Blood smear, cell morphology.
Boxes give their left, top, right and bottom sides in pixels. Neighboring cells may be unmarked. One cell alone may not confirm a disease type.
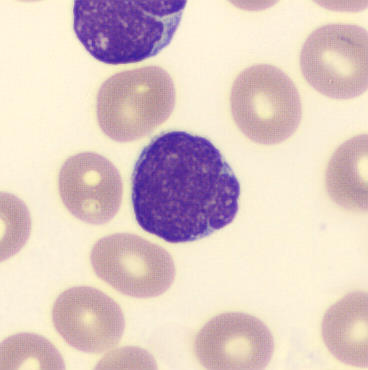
Mantle cell lymphoma cell: left=128, top=127, right=243, bottom=244